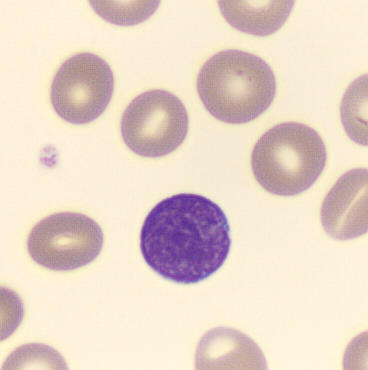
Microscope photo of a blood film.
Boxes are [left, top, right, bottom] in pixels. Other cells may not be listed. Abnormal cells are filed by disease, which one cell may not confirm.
Follicular lymphoma cell: [137, 189, 233, 285]